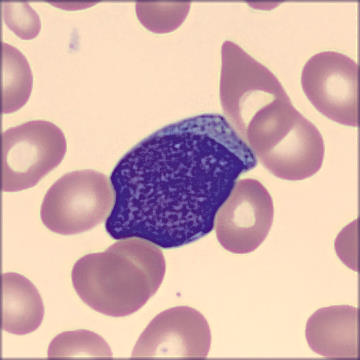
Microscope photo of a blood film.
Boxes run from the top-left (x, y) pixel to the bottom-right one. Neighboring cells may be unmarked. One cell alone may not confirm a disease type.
Undifferentiated blast: (104, 114) to (255, 251)